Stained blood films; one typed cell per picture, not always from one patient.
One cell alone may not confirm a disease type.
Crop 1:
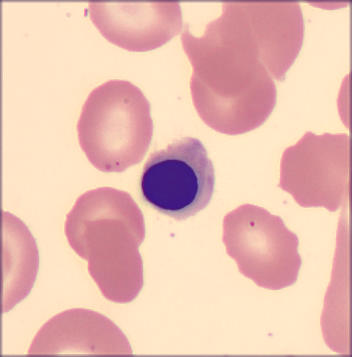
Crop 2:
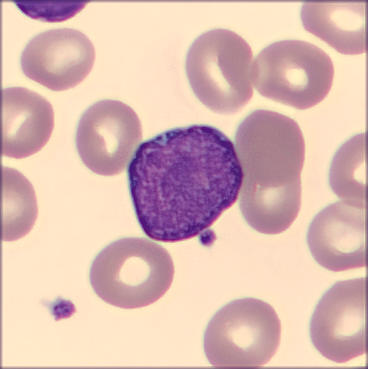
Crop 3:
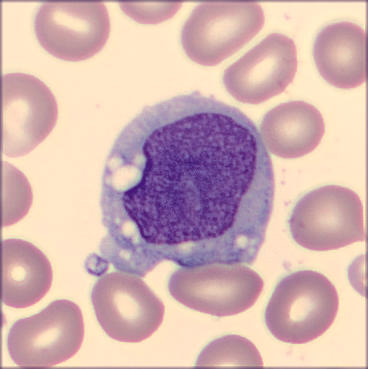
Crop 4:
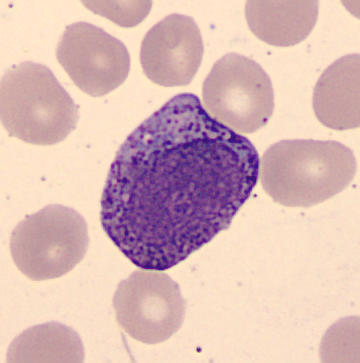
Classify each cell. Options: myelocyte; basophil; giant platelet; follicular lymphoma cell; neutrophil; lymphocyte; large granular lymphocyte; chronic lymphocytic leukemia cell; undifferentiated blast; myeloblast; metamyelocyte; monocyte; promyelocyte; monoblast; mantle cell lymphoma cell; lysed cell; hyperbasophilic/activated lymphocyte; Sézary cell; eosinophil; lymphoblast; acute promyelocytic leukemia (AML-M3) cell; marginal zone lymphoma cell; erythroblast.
Crop 1: erythroblast
Crop 2: lymphoblast
Crop 3: monoblast
Crop 4: promyelocyte